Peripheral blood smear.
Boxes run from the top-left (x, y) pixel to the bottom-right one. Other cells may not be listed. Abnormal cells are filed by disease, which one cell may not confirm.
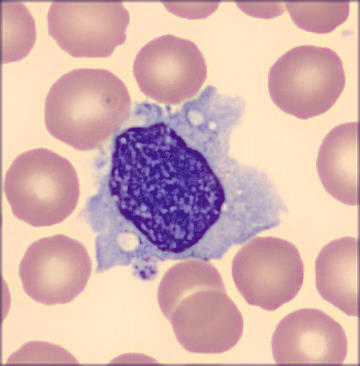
Marginal zone lymphoma cell: (85, 87) to (279, 283)